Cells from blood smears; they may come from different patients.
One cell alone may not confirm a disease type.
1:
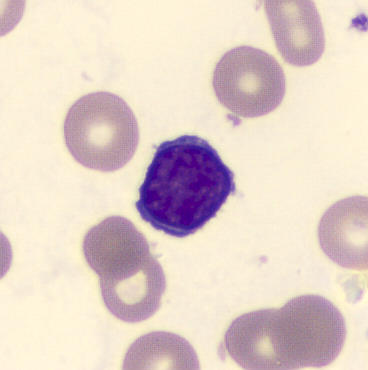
Lymphocyte.
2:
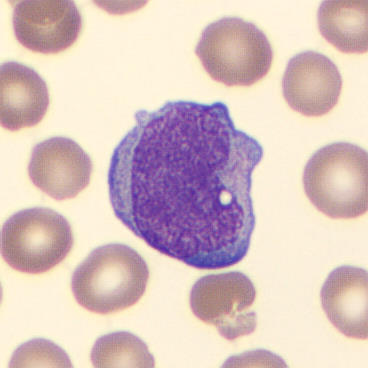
Acute promyelocytic leukemia (AML-M3) cell.